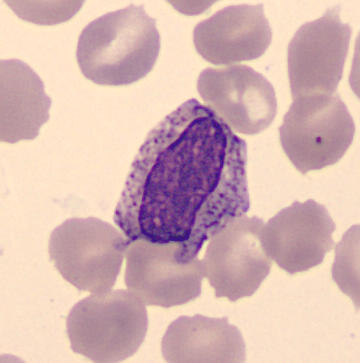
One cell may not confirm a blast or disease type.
Blood smear, cell morphology.
Myelocyte.